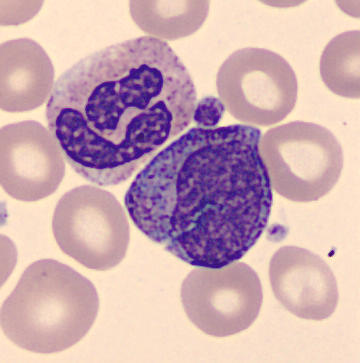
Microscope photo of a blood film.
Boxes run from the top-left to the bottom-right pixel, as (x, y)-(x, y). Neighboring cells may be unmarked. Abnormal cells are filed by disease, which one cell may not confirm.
Myelocyte: (124, 107)-(273, 269)